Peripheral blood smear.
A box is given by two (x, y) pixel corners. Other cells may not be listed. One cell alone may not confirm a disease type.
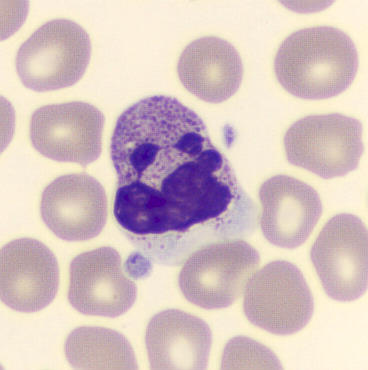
(107, 92)-(250, 267): neutrophil